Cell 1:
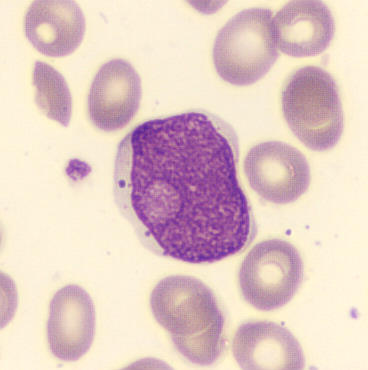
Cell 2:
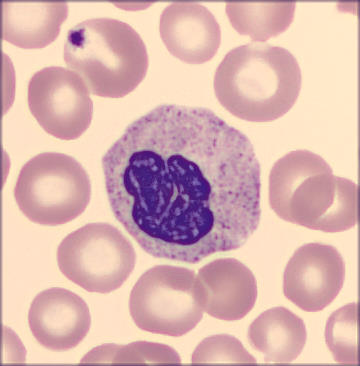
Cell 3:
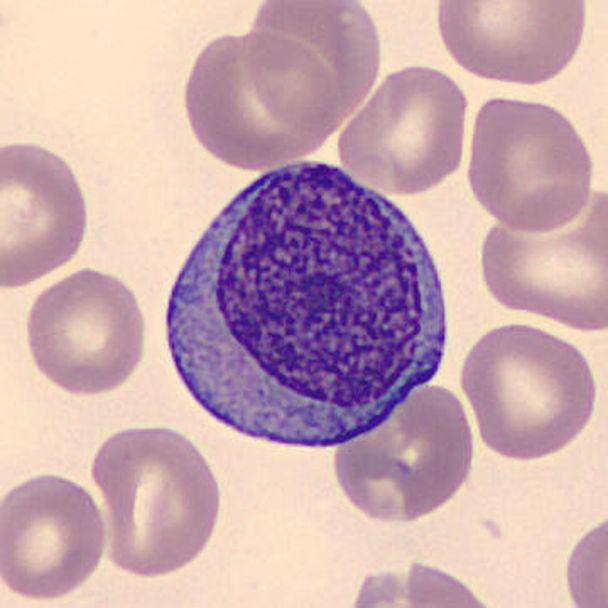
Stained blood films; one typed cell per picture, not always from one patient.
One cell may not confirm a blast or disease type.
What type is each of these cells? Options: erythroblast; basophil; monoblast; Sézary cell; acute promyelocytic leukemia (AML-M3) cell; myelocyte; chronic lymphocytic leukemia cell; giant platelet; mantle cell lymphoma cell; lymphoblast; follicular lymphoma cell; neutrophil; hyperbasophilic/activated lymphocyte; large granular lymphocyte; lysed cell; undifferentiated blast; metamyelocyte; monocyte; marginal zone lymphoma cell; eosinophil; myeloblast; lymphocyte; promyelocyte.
Cell 1: lymphoblast
Cell 2: neutrophil
Cell 3: monoblast